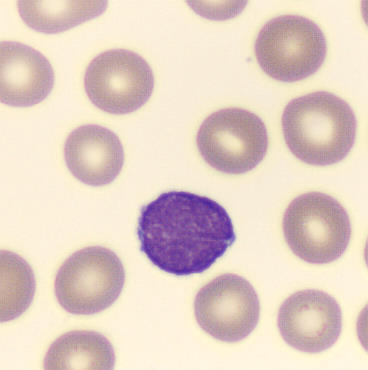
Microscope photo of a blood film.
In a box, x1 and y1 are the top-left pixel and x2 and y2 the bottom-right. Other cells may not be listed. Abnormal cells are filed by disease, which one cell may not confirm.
Follicular lymphoma cell: x1=134 y1=188 x2=237 y2=277